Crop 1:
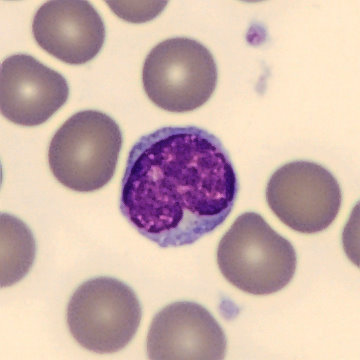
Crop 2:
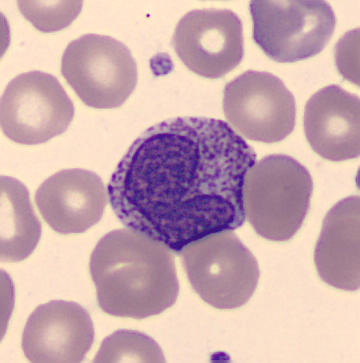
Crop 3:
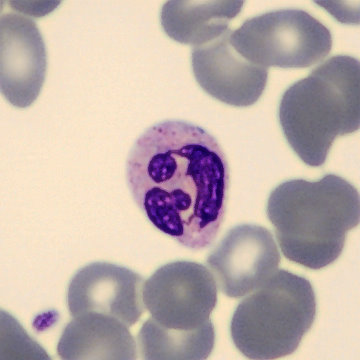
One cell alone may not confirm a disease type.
Cells from blood smears; they may come from different patients.
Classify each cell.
Crop 1: follicular lymphoma cell
Crop 2: metamyelocyte
Crop 3: neutrophil